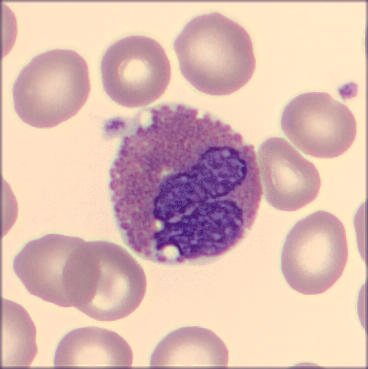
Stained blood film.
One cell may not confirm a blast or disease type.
Eosinophil.